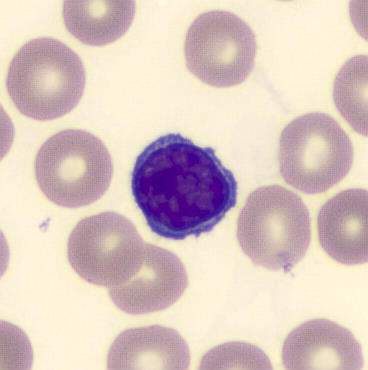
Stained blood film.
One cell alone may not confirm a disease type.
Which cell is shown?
This is a lymphocyte.